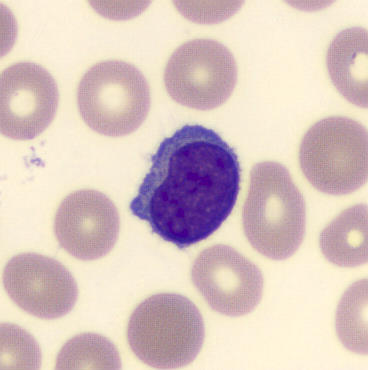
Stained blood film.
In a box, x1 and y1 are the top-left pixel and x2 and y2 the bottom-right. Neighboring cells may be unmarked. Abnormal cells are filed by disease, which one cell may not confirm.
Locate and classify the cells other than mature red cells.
Lymphocyte: x1=129 y1=120 x2=244 y2=249